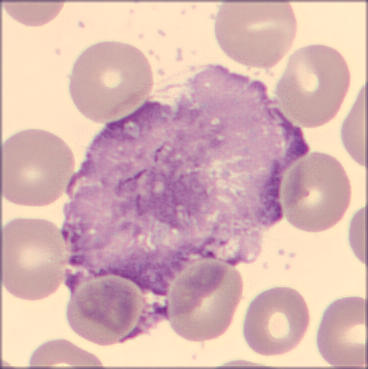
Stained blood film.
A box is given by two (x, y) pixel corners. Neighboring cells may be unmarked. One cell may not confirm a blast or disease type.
(62, 64)-(307, 349): lysed cell